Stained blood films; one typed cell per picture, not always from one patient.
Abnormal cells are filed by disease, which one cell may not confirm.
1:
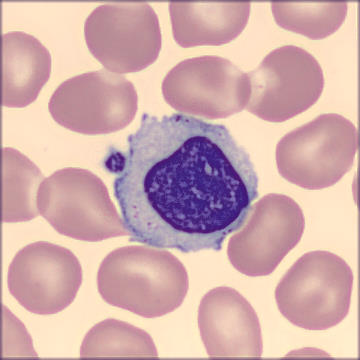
Large granular lymphocyte.
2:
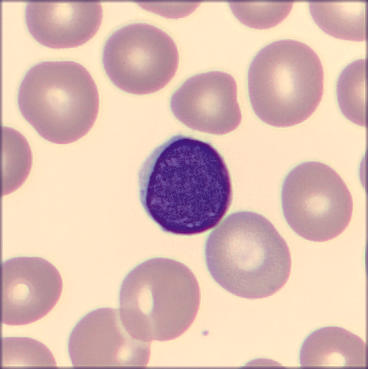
Follicular lymphoma cell.
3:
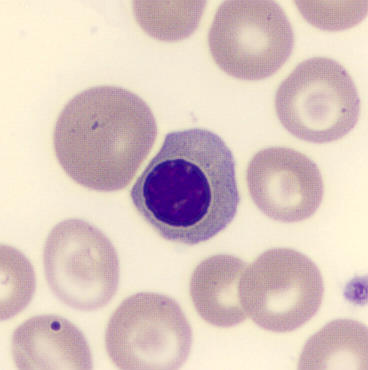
Erythroblast.
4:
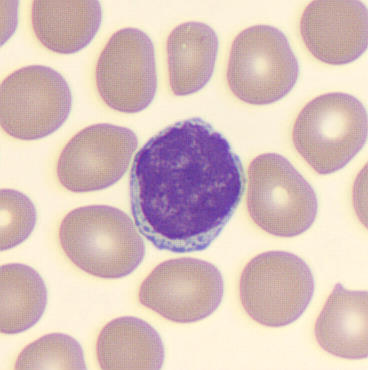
Chronic lymphocytic leukemia cell.
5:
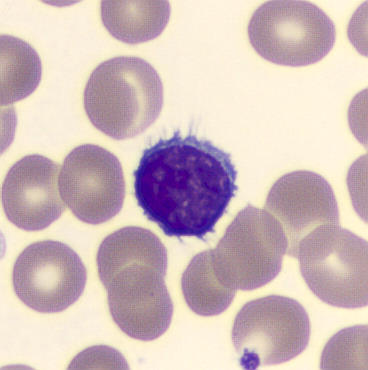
Lymphocyte.
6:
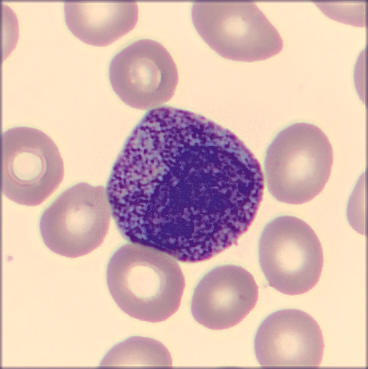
Myelocyte.